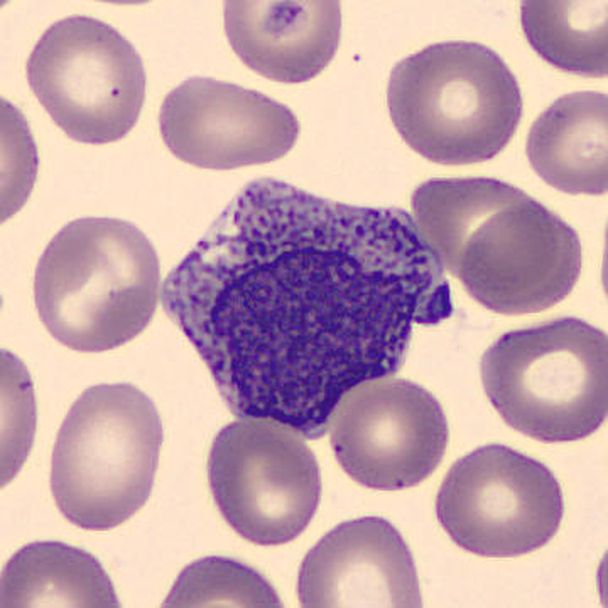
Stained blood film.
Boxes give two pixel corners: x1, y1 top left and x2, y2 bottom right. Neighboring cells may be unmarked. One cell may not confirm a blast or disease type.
x1=159 y1=175 x2=444 y2=440: myelocyte